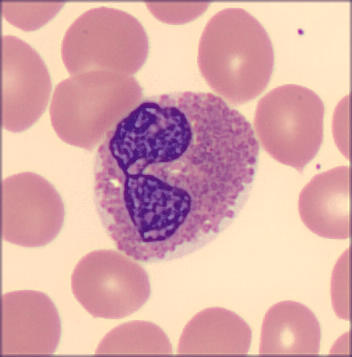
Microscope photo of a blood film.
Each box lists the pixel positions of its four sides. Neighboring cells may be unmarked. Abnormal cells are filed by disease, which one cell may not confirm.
Eosinophil: left=91, top=88, right=260, bottom=264